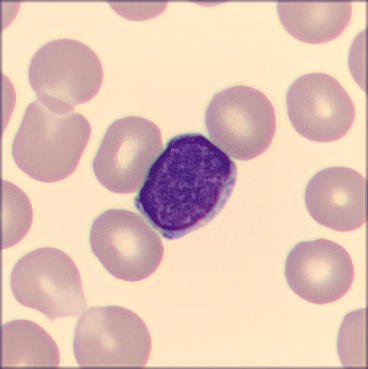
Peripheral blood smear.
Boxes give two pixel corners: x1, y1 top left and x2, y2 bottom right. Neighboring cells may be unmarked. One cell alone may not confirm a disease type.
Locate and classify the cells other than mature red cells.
Chronic lymphocytic leukemia cell: x1=135 y1=131 x2=237 y2=239